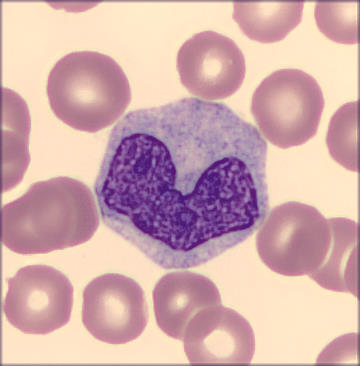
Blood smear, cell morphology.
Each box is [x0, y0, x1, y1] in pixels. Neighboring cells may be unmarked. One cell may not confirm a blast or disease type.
[91, 97, 271, 271]: monocyte